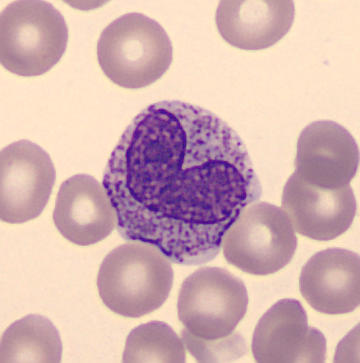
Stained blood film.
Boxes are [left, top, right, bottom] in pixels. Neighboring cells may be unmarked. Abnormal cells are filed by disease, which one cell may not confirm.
Metamyelocyte: [101, 99, 260, 266]